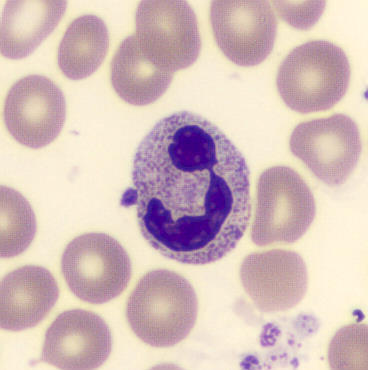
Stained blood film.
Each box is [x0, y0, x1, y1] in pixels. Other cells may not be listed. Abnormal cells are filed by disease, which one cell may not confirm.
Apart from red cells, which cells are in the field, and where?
Neutrophil: [128, 108, 254, 267]